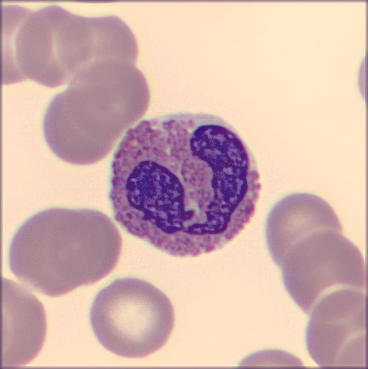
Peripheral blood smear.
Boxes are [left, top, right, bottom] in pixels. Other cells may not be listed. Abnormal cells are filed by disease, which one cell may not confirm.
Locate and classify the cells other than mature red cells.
Eosinophil: [108, 107, 262, 258]